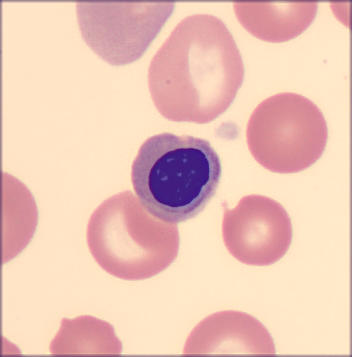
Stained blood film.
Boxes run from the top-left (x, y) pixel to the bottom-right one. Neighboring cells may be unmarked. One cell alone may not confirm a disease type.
Erythroblast: (130, 131) to (222, 224)